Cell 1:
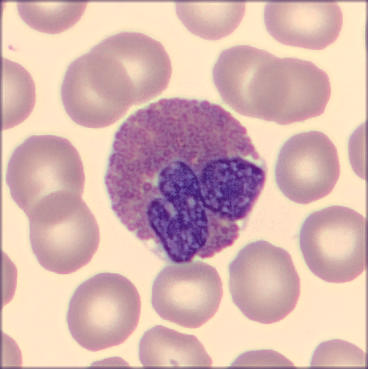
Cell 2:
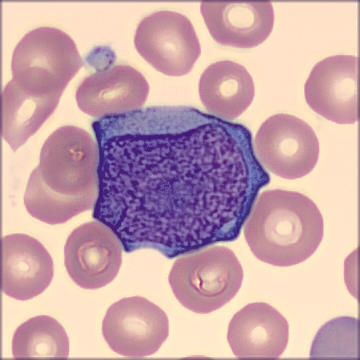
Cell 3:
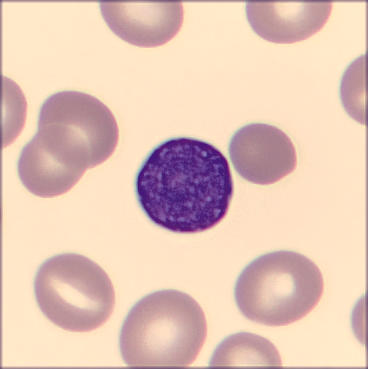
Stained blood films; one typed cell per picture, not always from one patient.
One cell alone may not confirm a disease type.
Cell 1: eosinophil
Cell 2: lymphoblast
Cell 3: lymphoblast